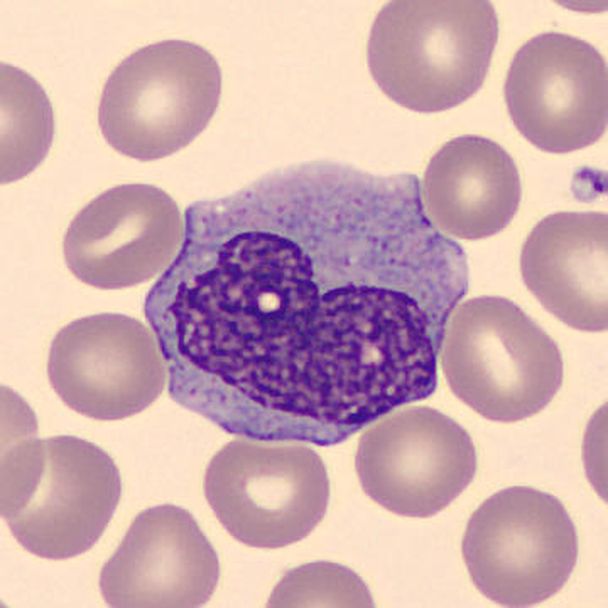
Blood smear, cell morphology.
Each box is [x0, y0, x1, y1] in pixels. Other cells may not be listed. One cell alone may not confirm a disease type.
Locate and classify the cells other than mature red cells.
Monocyte: [141, 159, 472, 452]